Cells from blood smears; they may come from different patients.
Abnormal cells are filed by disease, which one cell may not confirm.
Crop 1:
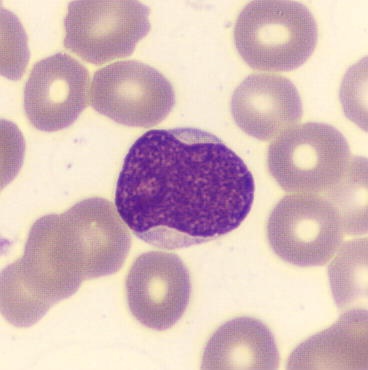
Myeloblast or undifferentiated blast (labeled differently on repeated readings).
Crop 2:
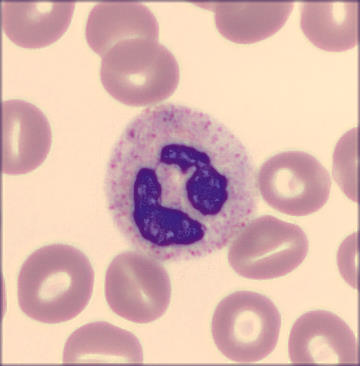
Neutrophil.
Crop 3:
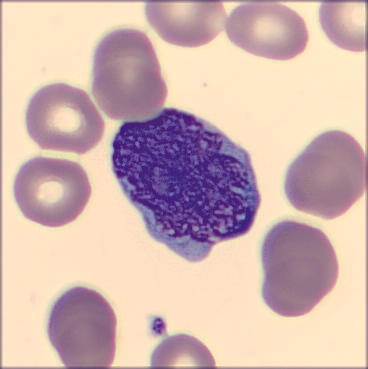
Lymphoblast.
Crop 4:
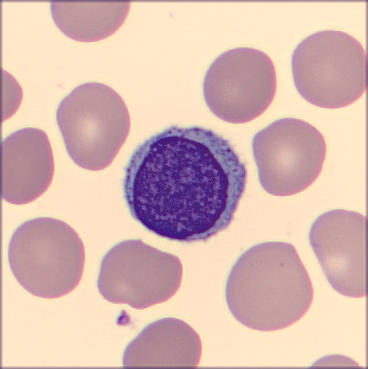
Lymphocyte.